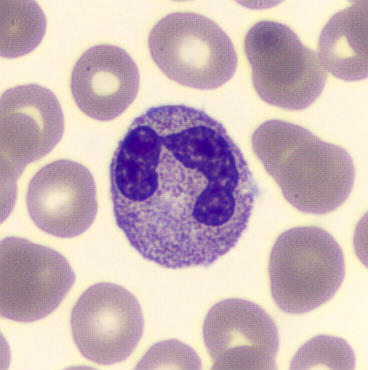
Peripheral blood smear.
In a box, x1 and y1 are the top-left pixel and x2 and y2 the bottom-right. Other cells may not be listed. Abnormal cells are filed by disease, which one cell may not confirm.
x1=104 y1=101 x2=260 y2=271: neutrophil